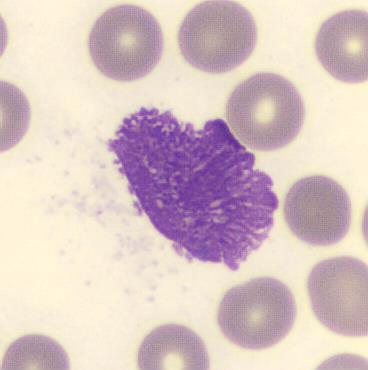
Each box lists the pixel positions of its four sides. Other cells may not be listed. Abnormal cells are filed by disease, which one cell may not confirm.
Peripheral blood smear.
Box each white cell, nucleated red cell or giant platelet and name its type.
Lysed cell: left=109, top=106, right=279, bottom=269